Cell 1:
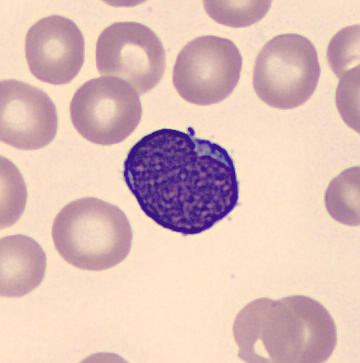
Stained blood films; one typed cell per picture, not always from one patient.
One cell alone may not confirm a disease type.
Lymphoblast.
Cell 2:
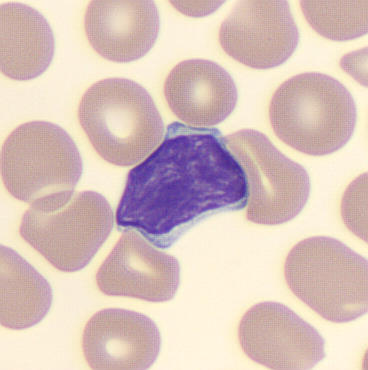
Chronic lymphocytic leukemia cell.
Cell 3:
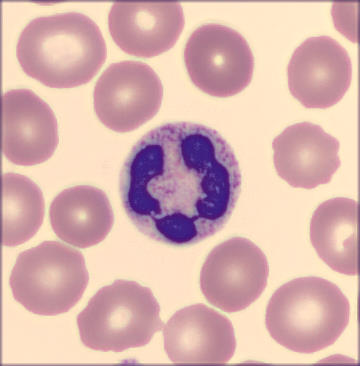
Neutrophil.
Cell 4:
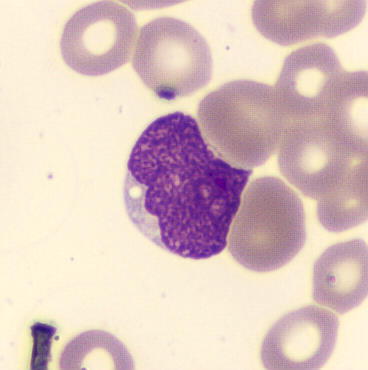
Myeloblast.
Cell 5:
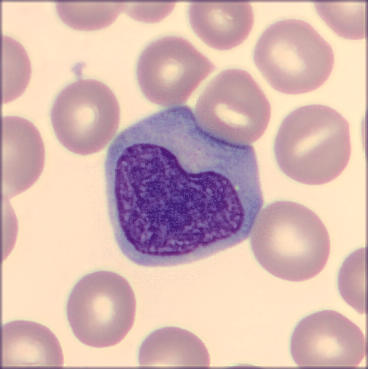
Hyperbasophilic/activated lymphocyte.
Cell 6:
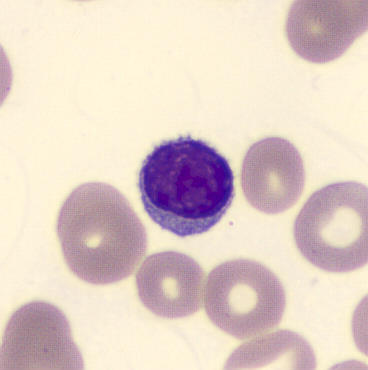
Lymphocyte.